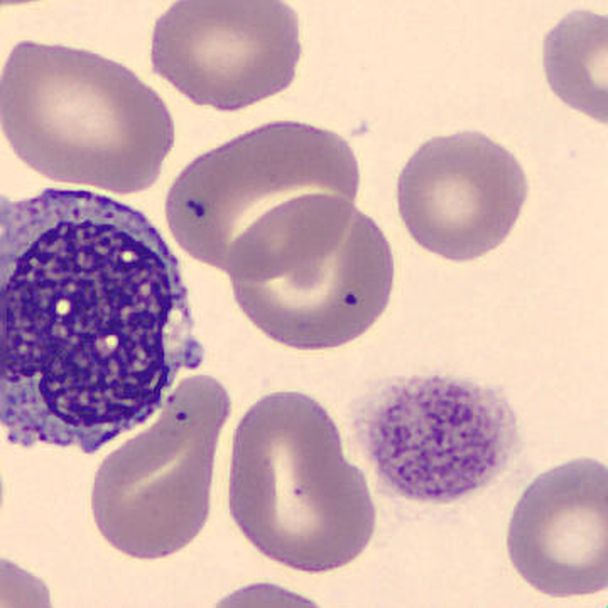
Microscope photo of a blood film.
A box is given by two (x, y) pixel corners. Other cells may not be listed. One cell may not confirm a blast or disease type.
(0, 182)-(198, 456): monocyte
(352, 344)-(540, 524): giant platelet